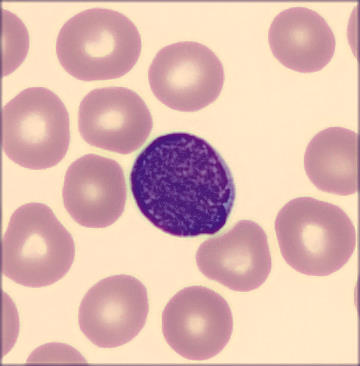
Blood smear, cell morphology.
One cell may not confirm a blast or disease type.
The cell is a follicular lymphoma cell.